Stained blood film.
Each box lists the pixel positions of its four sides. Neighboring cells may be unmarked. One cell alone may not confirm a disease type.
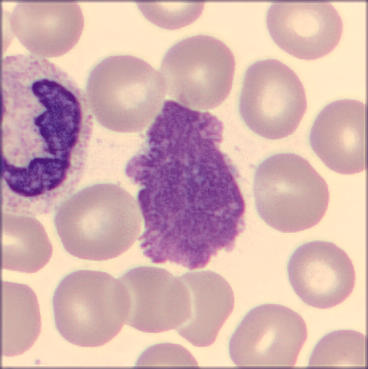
left=0, top=48, right=99, bottom=159: neutrophil
left=125, top=102, right=247, bottom=268: lysed cell